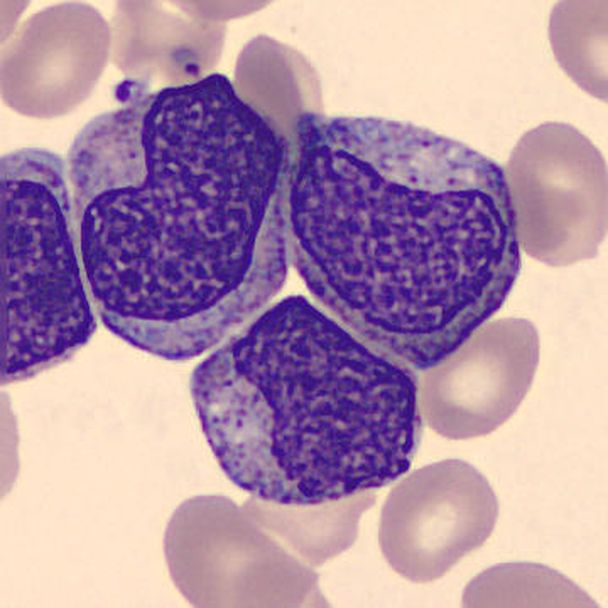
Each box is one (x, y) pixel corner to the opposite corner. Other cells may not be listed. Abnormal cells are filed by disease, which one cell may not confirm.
Stained blood film.
Metamyelocyte: (65, 71) to (295, 365)
Myelocyte: (190, 287) to (423, 544)
Myelocyte: (284, 115) to (524, 367)
3 cells are marked: myelocyte (2) and metamyelocyte (1).